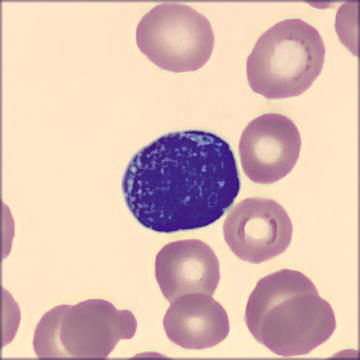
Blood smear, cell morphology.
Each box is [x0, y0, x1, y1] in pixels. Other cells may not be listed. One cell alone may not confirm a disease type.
[121, 127, 241, 234]: undifferentiated blast